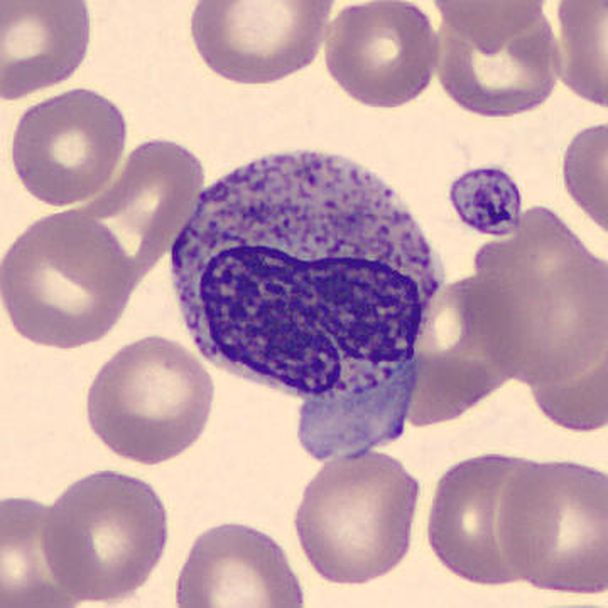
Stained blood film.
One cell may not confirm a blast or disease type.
Metamyelocyte.